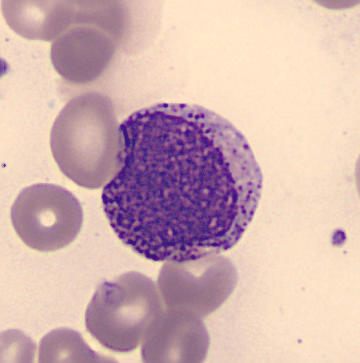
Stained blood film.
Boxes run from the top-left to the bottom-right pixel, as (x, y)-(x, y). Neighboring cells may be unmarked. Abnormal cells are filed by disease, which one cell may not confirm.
Myelocyte: (98, 99)-(265, 264)